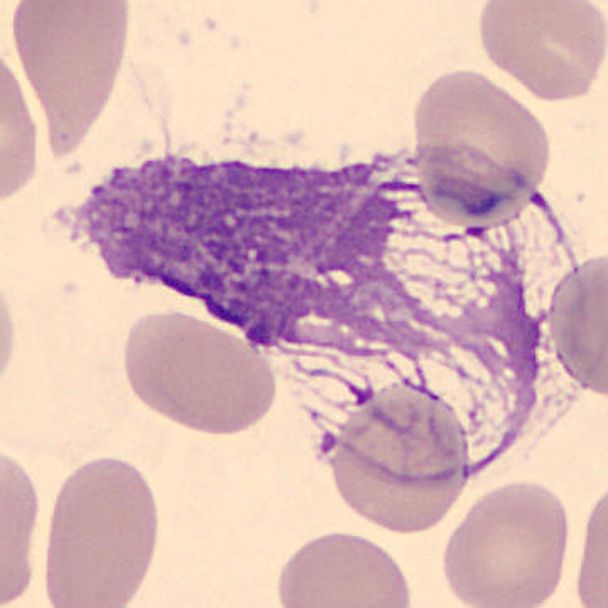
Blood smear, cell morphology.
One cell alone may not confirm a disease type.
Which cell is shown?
Lysed cell.